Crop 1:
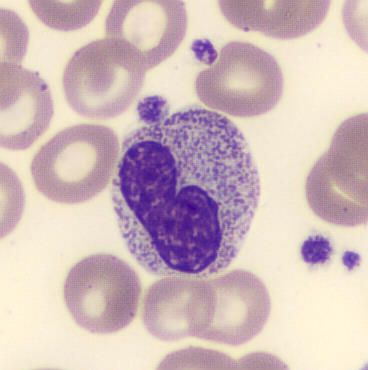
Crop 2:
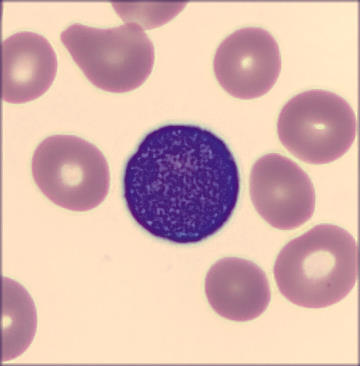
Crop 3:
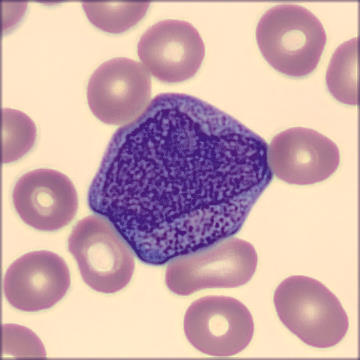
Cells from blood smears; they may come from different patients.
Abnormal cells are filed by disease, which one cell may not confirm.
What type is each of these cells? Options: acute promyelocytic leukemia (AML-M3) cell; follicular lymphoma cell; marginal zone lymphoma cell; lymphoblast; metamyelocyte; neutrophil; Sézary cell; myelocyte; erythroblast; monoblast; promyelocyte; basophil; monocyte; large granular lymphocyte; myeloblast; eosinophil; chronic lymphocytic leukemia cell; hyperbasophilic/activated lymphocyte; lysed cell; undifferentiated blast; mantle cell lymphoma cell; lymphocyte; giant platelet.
Crop 1: metamyelocyte
Crop 2: lymphoblast
Crop 3: acute promyelocytic leukemia (AML-M3) cell